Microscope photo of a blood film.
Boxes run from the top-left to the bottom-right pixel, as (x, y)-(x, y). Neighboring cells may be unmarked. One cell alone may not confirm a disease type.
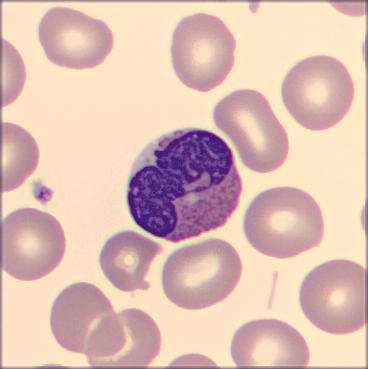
(126, 126)-(242, 243): eosinophil